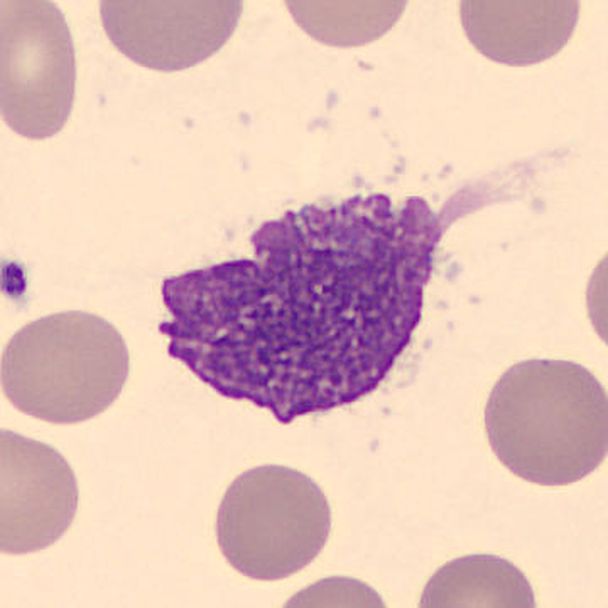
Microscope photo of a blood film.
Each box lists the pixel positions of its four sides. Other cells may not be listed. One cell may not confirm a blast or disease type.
Lysed cell: left=159, top=191, right=440, bottom=426